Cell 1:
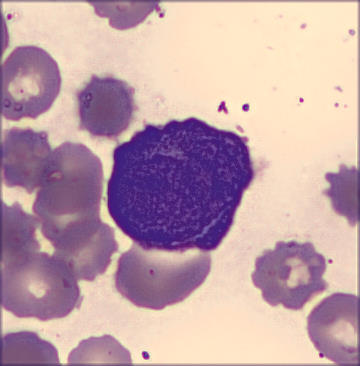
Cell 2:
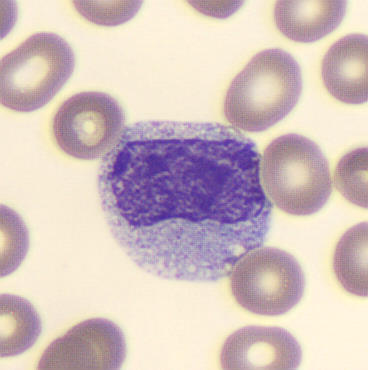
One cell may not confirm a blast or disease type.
Stained blood films; one typed cell per picture, not always from one patient.
Cell 1: acute promyelocytic leukemia (AML-M3) cell
Cell 2: metamyelocyte